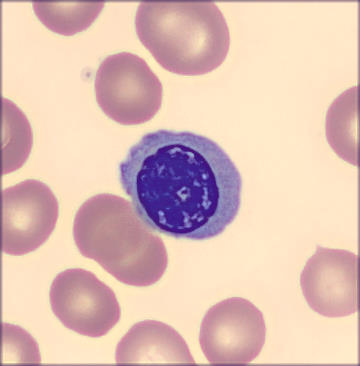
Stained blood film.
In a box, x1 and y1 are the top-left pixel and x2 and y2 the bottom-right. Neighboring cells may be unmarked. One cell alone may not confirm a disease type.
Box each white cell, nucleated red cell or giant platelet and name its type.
Erythroblast: x1=119 y1=127 x2=243 y2=240